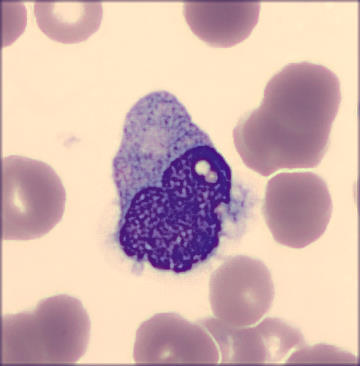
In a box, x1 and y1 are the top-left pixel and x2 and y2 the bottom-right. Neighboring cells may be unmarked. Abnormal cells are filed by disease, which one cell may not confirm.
Stained blood film.
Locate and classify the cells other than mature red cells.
Monocyte: x1=104 y1=89 x2=233 y2=279